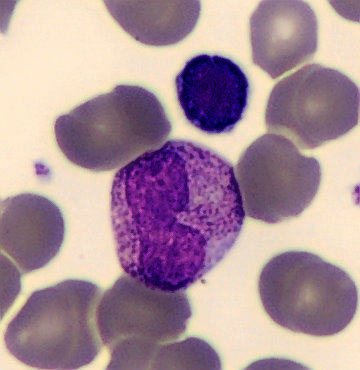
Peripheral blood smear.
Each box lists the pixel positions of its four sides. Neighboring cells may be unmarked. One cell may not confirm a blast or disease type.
Metamyelocyte: left=107, top=138, right=244, bottom=291